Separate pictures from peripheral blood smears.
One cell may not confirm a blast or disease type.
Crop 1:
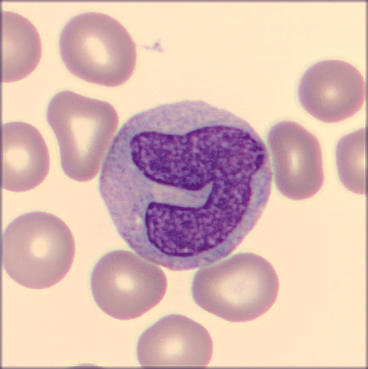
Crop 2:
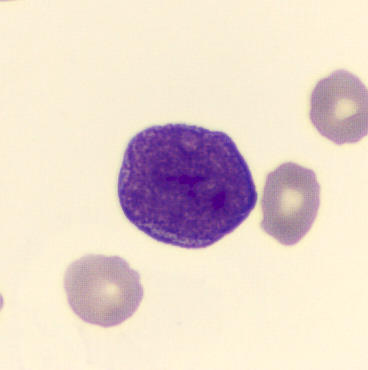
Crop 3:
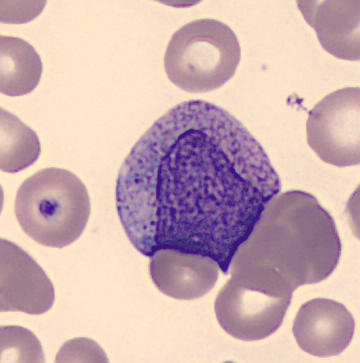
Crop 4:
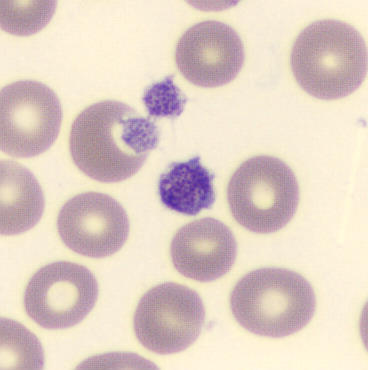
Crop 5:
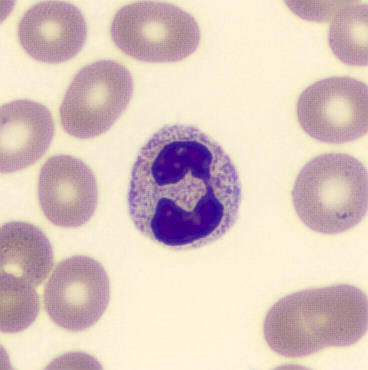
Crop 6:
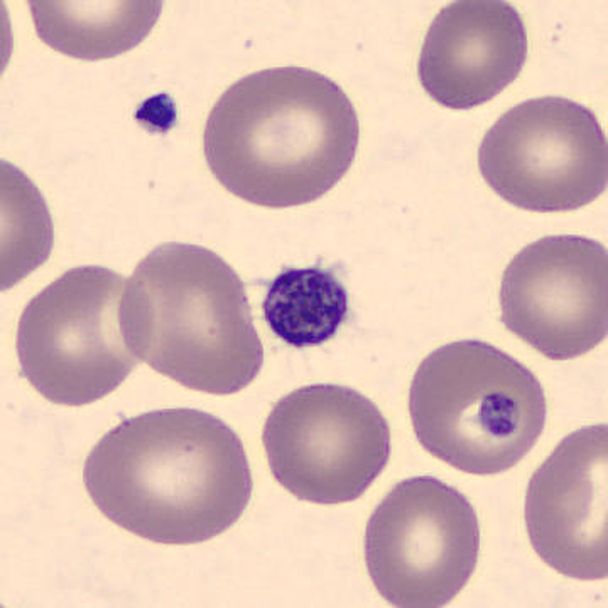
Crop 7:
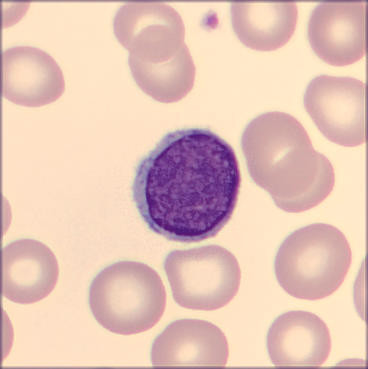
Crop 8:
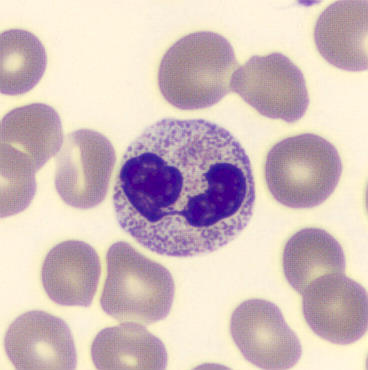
Crop 1: monocyte
Crop 2: acute promyelocytic leukemia (AML-M3) cell
Crop 3: myelocyte
Crop 4: giant platelet
Crop 5: neutrophil
Crop 6: giant platelet
Crop 7: marginal zone lymphoma cell
Crop 8: neutrophil